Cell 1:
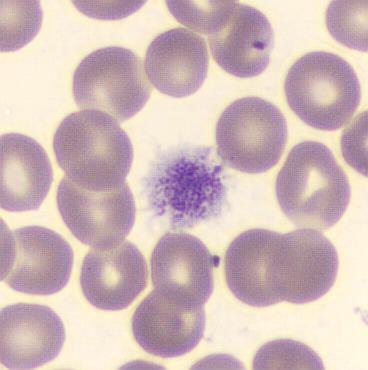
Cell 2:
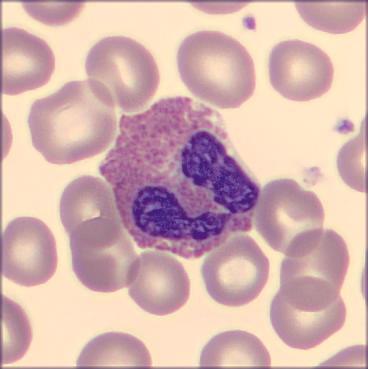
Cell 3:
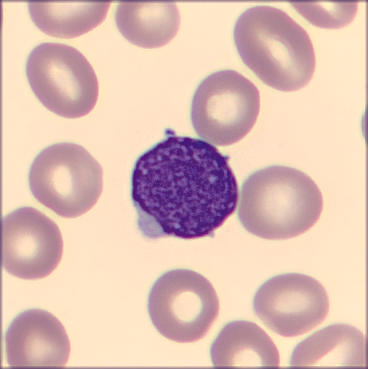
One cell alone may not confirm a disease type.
Stained blood films; one typed cell per picture, not always from one patient.
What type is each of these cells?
Cell 1: giant platelet
Cell 2: eosinophil
Cell 3: lymphoblast